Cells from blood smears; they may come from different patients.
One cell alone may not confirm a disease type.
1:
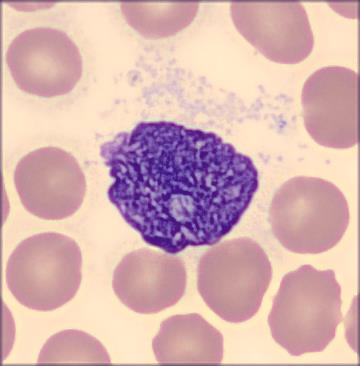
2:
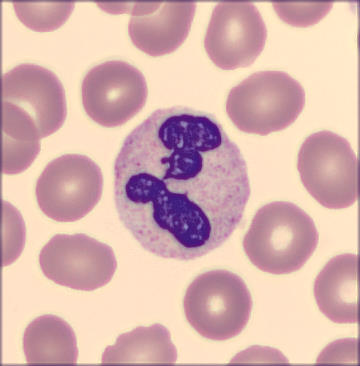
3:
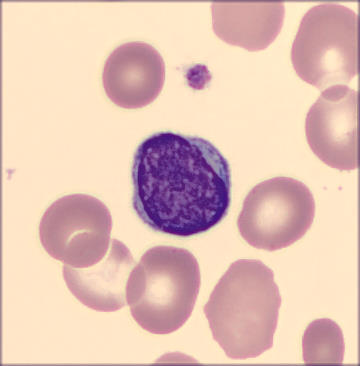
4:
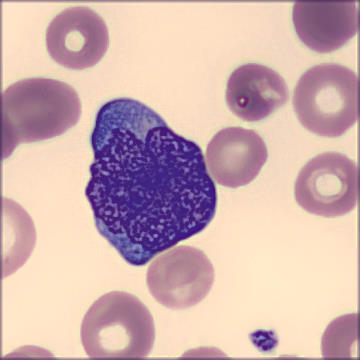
1: lysed cell
2: neutrophil
3: chronic lymphocytic leukemia cell
4: undifferentiated blast